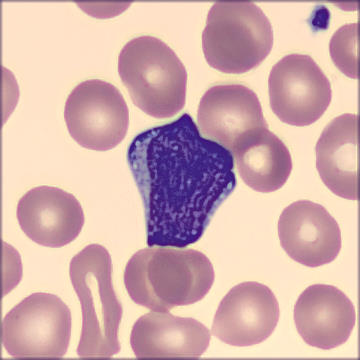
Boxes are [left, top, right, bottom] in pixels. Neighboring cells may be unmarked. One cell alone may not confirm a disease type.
Microscope photo of a blood film.
Lymphoblast: [126, 113, 237, 246]